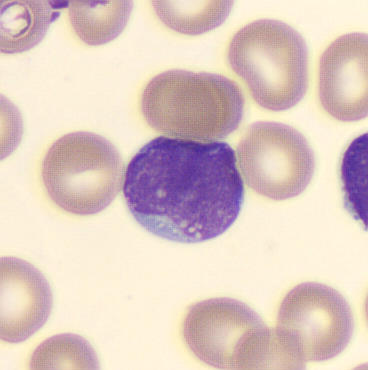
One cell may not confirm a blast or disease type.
Peripheral blood smear.
The cell is a lymphoblast.